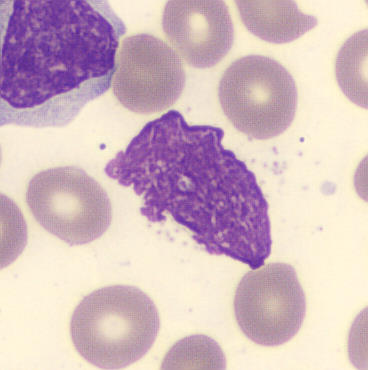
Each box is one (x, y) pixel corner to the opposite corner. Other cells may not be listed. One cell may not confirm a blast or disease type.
Peripheral blood smear.
Lysed cell: (106, 110) to (272, 269)